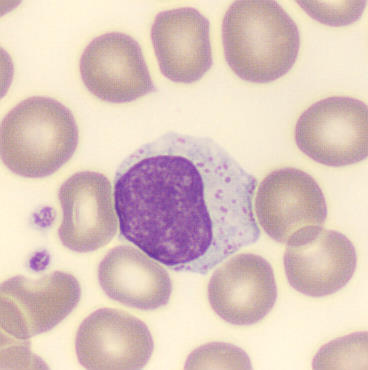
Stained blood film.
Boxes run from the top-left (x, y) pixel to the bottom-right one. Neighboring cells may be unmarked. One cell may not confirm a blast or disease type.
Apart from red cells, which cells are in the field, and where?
Large granular lymphocyte: (111, 128) to (259, 277)